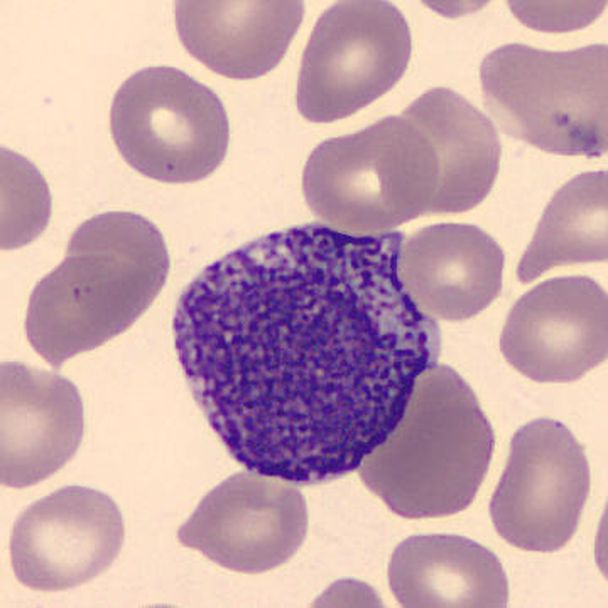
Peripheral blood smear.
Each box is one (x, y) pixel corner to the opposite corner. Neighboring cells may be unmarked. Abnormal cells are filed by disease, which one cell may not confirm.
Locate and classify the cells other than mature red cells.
Promyelocyte: (168, 218) to (440, 489)